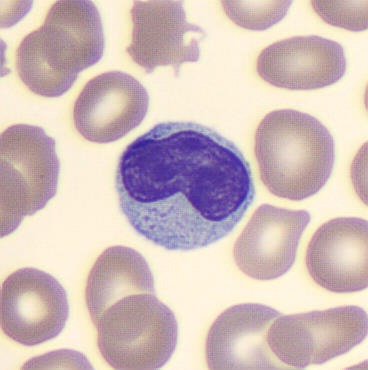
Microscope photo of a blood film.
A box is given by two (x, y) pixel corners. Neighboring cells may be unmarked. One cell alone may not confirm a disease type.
Large granular lymphocyte: (112, 117)-(258, 254)